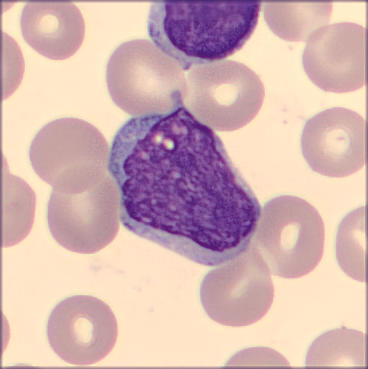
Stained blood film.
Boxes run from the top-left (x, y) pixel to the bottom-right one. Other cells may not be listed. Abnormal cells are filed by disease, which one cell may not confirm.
(104, 105) to (259, 267): chronic lymphocytic leukemia cell
(139, 0) to (255, 65): lysed cell